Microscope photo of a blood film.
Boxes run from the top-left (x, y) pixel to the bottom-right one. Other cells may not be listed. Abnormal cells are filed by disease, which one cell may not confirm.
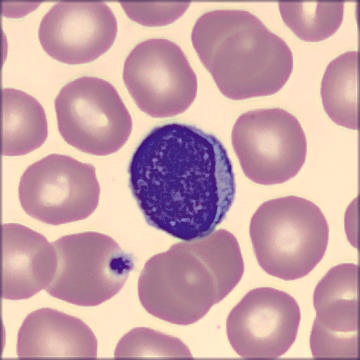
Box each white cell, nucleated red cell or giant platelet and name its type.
Chronic lymphocytic leukemia cell: (126, 120) to (237, 240)